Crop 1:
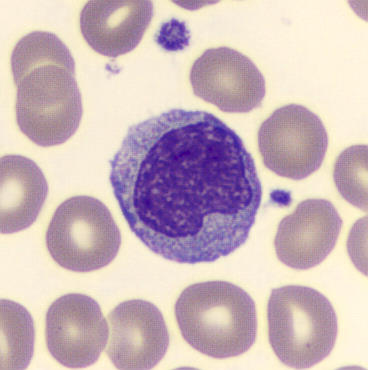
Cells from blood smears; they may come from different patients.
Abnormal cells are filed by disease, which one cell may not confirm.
Monocyte.
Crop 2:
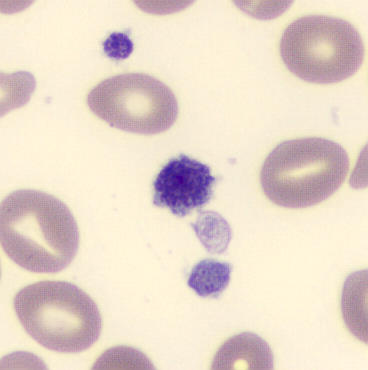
Giant platelet.
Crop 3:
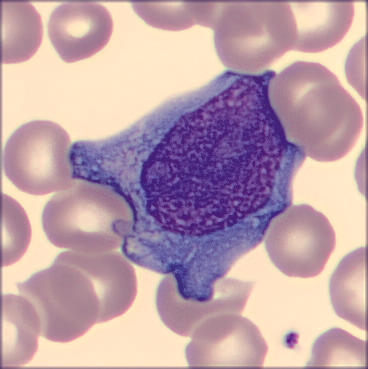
Hyperbasophilic/activated lymphocyte.
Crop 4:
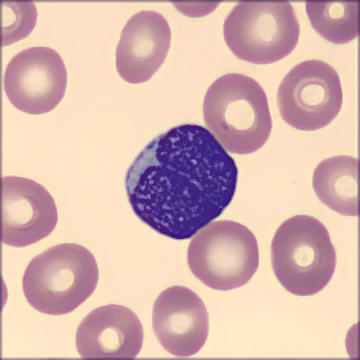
Undifferentiated blast.
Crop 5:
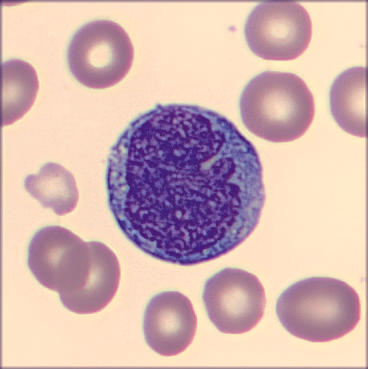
Monocyte.
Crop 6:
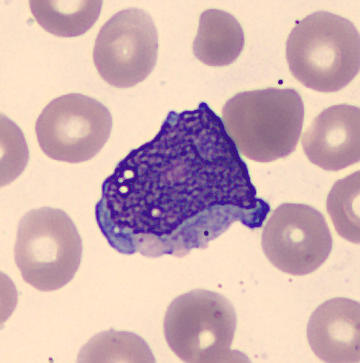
Myeloblast.